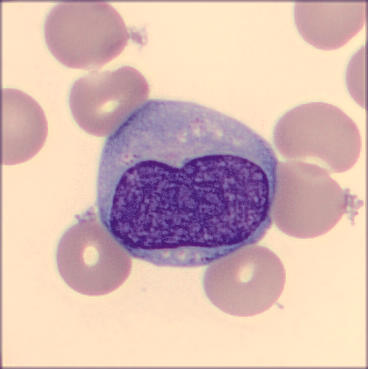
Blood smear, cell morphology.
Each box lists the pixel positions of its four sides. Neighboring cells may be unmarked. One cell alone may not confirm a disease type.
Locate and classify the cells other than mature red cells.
Hyperbasophilic/activated lymphocyte: left=93, top=97, right=279, bottom=271